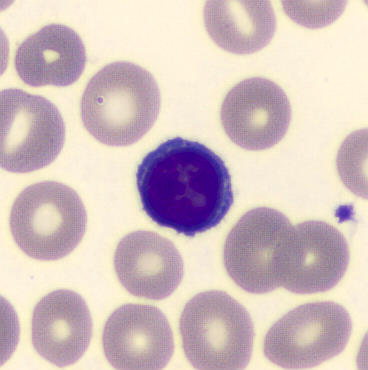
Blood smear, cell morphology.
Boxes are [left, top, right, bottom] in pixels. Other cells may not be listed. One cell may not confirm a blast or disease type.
[134, 135, 235, 237]: lymphocyte